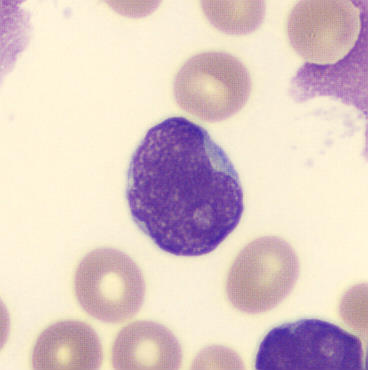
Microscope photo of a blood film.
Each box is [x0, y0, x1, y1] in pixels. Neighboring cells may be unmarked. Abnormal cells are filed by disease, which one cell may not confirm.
Mantle cell lymphoma cell: [123, 115, 247, 260]